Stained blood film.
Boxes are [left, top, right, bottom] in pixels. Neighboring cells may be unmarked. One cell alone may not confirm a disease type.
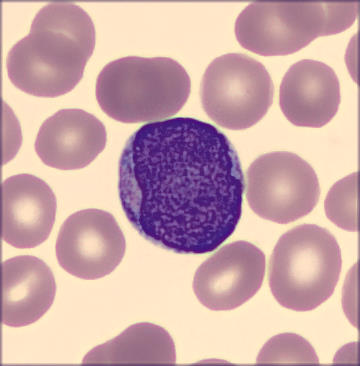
[115, 117, 246, 256]: acute promyelocytic leukemia (AML-M3) cell